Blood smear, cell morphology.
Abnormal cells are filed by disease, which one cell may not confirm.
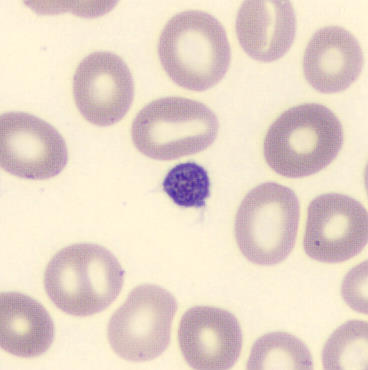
Giant platelet.